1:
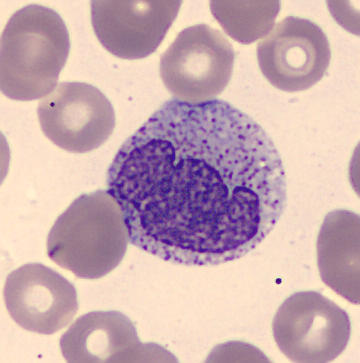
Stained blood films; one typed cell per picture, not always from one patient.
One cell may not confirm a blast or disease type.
Metamyelocyte.
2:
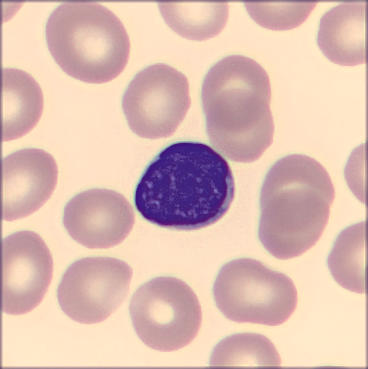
Chronic lymphocytic leukemia cell.
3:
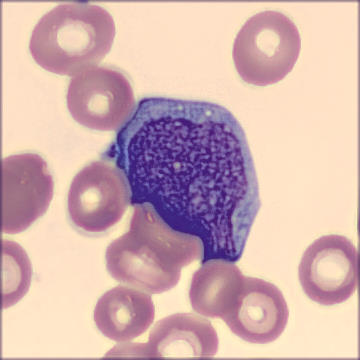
Undifferentiated blast.
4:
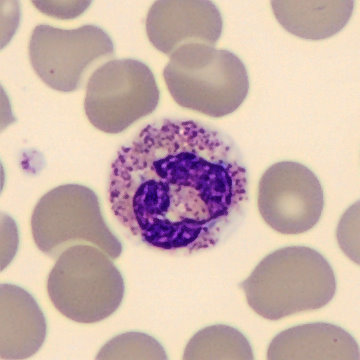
Neutrophil.
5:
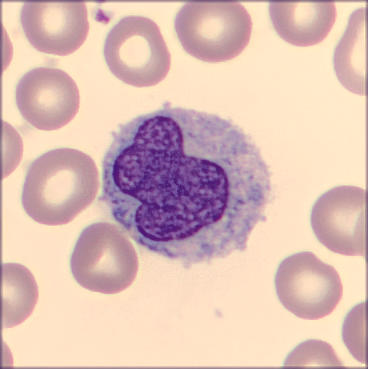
Monocyte.
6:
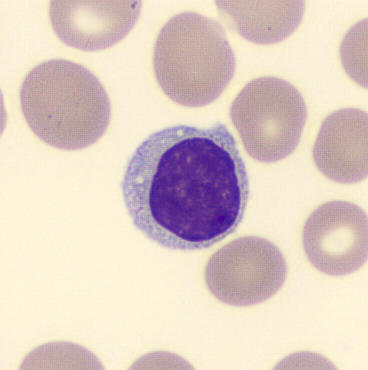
Lymphocyte.
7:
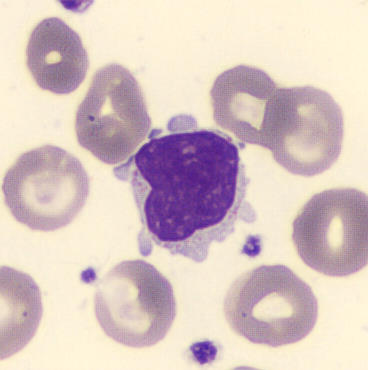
Lymphocyte.
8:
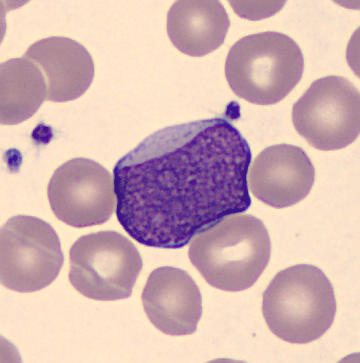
Lymphoblast.